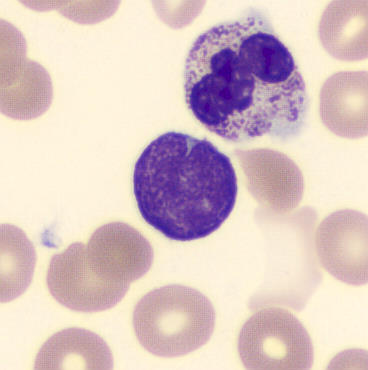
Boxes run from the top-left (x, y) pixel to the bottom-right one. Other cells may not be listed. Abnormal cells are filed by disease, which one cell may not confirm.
Stained blood film.
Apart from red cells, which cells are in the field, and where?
Mantle cell lymphoma cell: (130, 128) to (239, 242)
Neutrophil: (183, 17) to (314, 133)